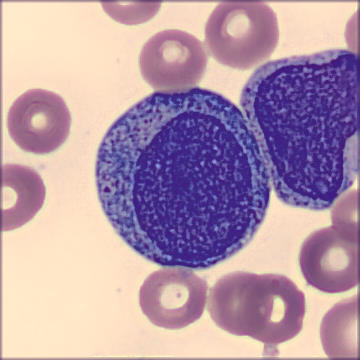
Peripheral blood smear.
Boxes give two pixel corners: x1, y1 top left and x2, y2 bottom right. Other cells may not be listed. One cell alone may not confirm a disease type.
x1=93 y1=84 x2=274 y2=271: acute promyelocytic leukemia (AML-M3) cell
x1=238 y1=47 x2=360 y2=211: acute promyelocytic leukemia (AML-M3) cell